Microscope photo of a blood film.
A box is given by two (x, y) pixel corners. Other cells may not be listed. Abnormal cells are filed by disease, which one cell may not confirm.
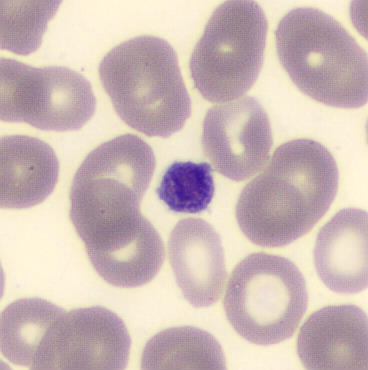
Giant platelet: (144, 149)-(221, 228)